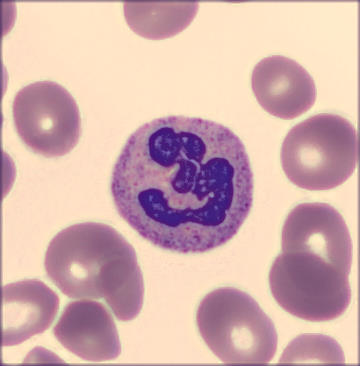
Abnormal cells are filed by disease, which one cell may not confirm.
Microscope photo of a blood film.
Classified as a neutrophil.